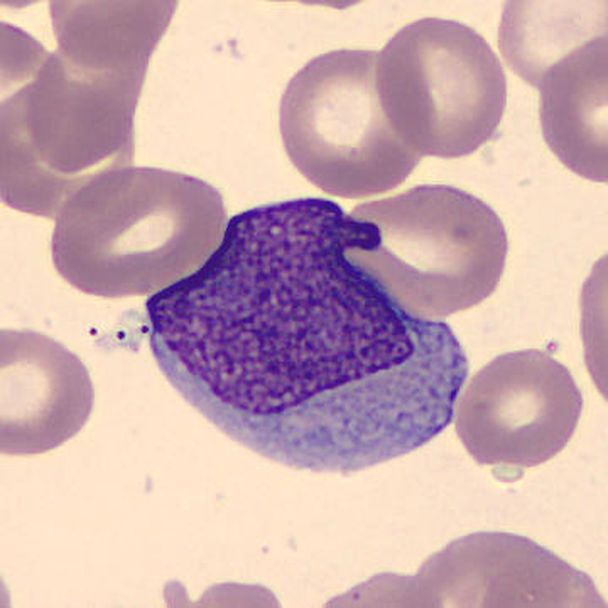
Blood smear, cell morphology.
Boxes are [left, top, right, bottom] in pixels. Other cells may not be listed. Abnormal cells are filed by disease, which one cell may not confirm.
Myeloblast: [146, 196, 464, 479]